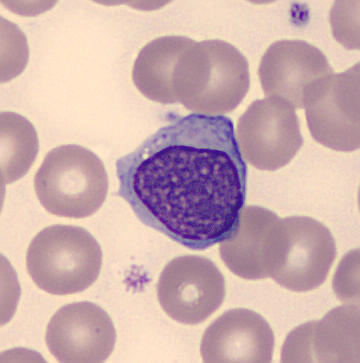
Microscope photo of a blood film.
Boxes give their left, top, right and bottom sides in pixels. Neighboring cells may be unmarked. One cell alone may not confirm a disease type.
Hyperbasophilic/activated lymphocyte: left=116, top=110, right=249, bottom=251